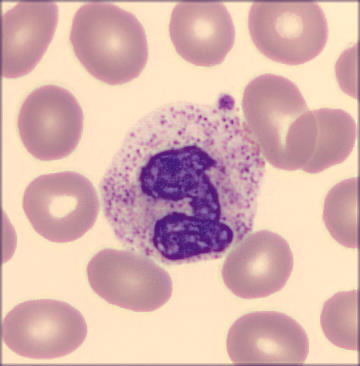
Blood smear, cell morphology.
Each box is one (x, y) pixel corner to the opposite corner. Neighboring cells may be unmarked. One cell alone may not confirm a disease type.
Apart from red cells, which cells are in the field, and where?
Neutrophil: (99, 98) to (265, 266)